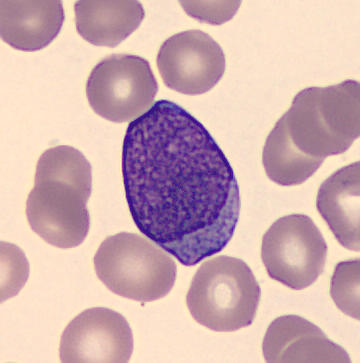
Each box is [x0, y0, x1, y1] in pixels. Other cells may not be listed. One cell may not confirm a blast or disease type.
Microscope photo of a blood film.
[119, 100, 243, 266]: myeloblast